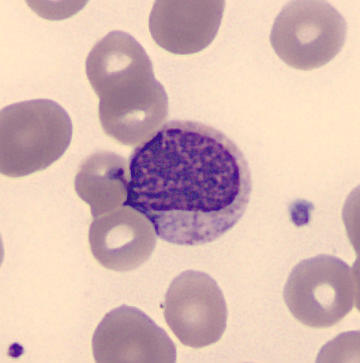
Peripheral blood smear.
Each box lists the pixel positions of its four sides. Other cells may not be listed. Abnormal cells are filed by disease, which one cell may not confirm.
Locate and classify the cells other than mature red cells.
Myelocyte: left=123, top=117, right=254, bottom=247